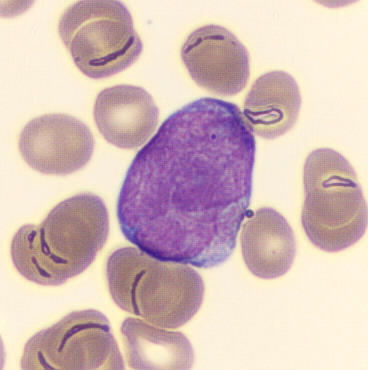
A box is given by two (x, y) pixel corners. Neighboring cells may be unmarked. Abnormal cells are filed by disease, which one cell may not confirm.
Peripheral blood smear.
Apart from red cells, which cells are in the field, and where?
Acute promyelocytic leukemia (AML-M3) cell: (113, 92)-(259, 273)